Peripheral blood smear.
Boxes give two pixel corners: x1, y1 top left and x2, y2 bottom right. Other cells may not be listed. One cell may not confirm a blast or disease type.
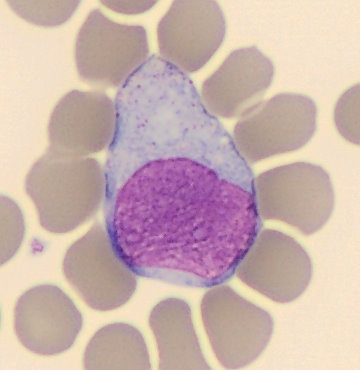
x1=99 y1=50 x2=261 y2=294: monocyte